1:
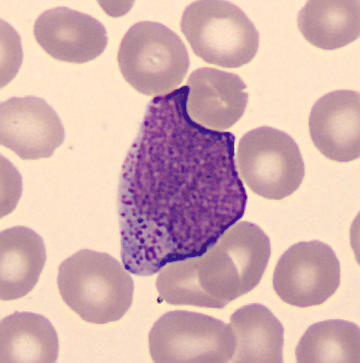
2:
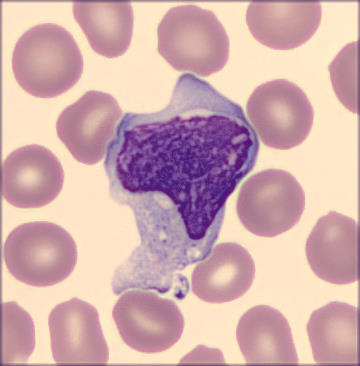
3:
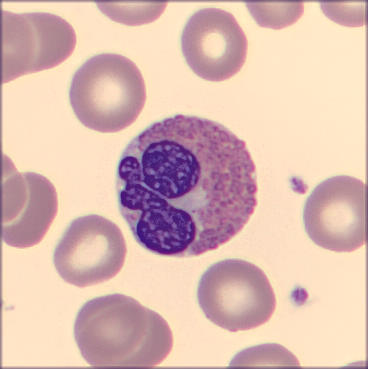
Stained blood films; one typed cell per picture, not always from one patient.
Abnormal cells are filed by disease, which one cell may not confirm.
1: large granular lymphocyte
2: hyperbasophilic/activated lymphocyte
3: eosinophil